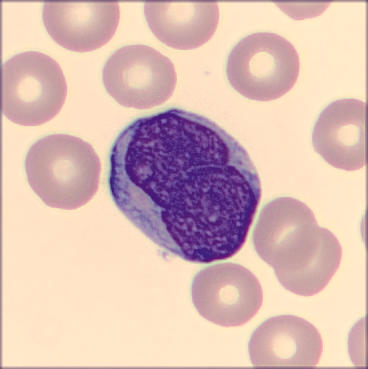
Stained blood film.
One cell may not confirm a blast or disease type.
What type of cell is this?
This is a lymphoblast.